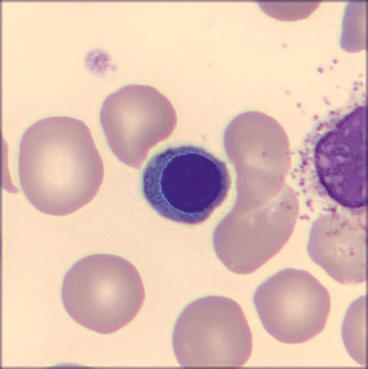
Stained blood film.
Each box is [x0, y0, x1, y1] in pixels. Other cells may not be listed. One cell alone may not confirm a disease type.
[140, 143, 230, 225]: erythroblast